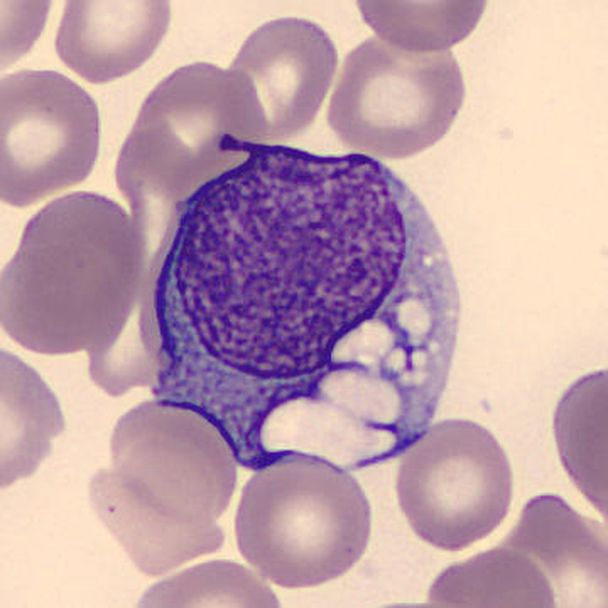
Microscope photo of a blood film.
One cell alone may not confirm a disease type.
This is a monoblast.